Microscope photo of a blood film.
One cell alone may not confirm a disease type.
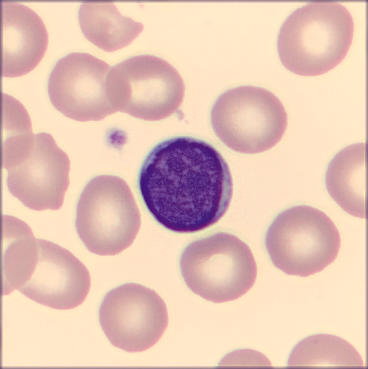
The cell is a lymphocyte.